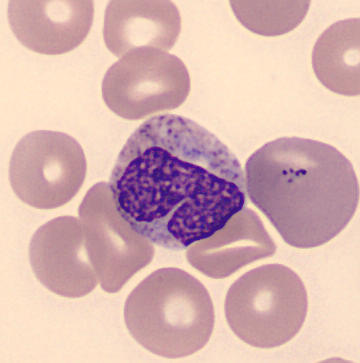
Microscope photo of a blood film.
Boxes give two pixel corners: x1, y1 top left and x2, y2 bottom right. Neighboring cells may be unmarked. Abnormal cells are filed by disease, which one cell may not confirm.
Metamyelocyte: x1=107 y1=112 x2=244 y2=251